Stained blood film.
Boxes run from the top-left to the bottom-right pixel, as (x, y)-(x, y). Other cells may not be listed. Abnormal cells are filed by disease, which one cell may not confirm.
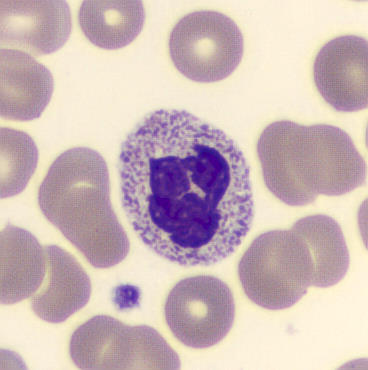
(116, 107)-(257, 268): neutrophil